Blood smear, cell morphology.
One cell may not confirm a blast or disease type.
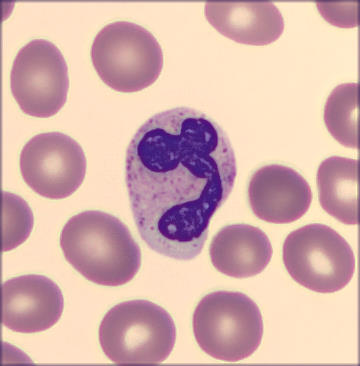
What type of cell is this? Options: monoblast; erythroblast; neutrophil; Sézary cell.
This is a neutrophil.